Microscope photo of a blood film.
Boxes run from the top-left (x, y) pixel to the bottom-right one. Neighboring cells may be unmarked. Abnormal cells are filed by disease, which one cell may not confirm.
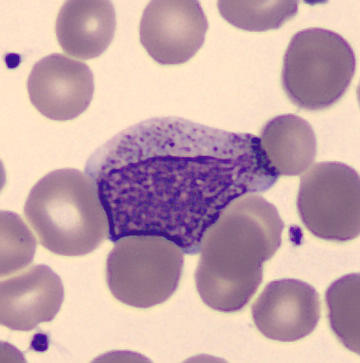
Myelocyte: (84, 114) to (278, 256)